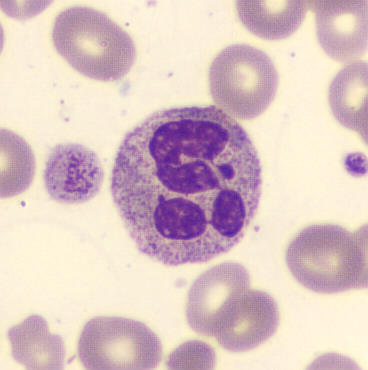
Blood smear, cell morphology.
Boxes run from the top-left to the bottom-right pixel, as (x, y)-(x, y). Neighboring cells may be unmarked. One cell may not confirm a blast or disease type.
(108, 104)-(265, 268): neutrophil